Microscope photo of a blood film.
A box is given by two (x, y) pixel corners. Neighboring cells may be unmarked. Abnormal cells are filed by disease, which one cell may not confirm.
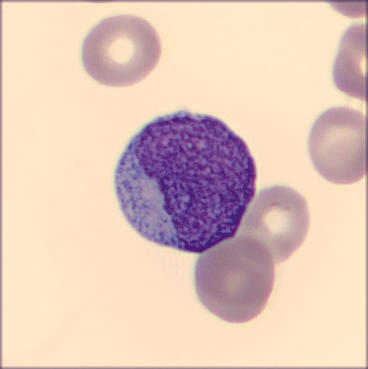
Myeloblast: (111, 107)-(257, 254)